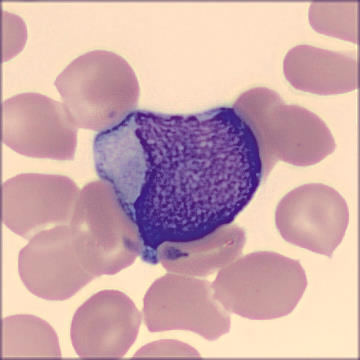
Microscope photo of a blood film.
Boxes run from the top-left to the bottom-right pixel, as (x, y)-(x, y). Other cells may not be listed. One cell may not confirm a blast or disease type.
(93, 104)-(265, 267): undifferentiated blast